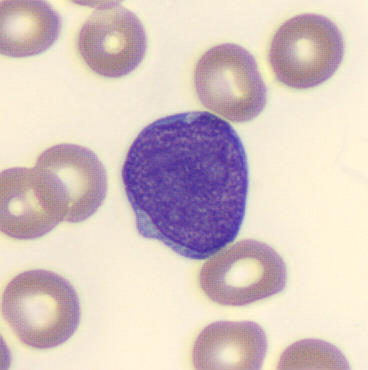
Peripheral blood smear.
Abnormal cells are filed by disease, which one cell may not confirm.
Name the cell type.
Myeloblast.